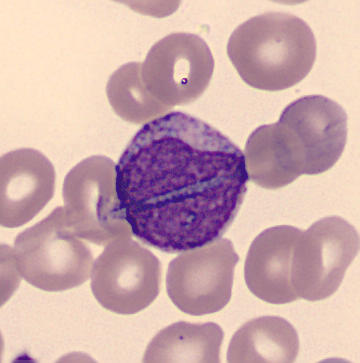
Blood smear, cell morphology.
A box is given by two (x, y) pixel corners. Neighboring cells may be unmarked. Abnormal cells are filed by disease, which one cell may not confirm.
Myelocyte: (112, 109)-(250, 255)